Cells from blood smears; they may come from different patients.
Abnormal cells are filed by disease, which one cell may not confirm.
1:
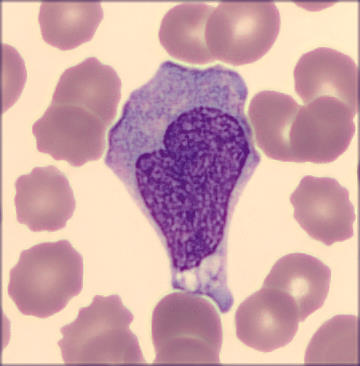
Monocyte.
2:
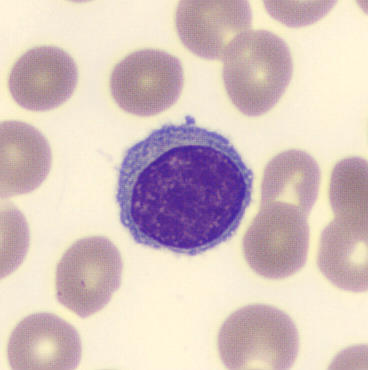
Marginal zone lymphoma cell.
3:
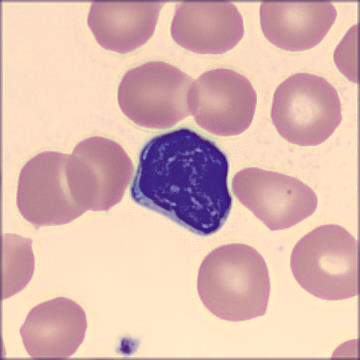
Chronic lymphocytic leukemia cell.
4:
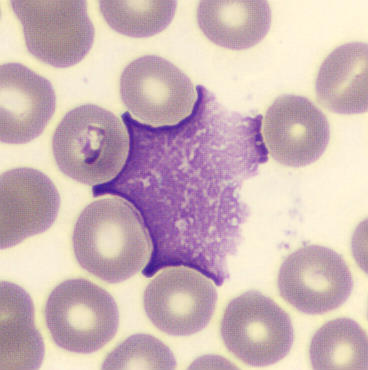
Lysed cell.
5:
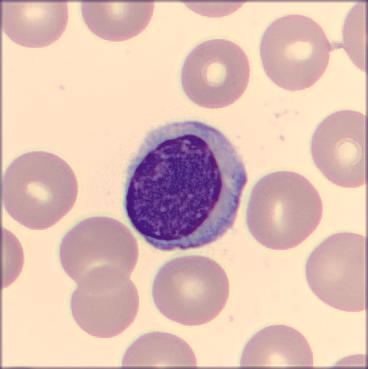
Chronic lymphocytic leukemia cell.
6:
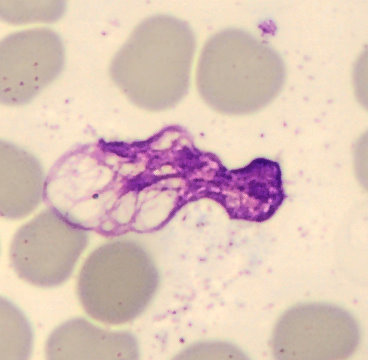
Lysed cell.